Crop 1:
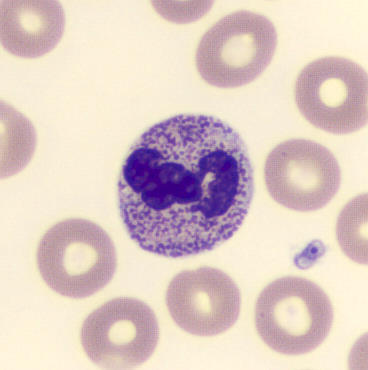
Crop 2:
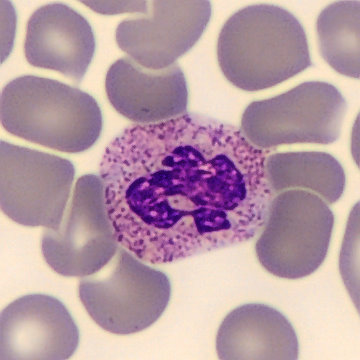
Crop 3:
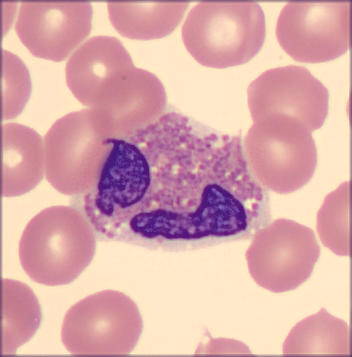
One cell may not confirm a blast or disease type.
Cells from blood smears; they may come from different patients.
Crop 1: neutrophil
Crop 2: neutrophil
Crop 3: eosinophil